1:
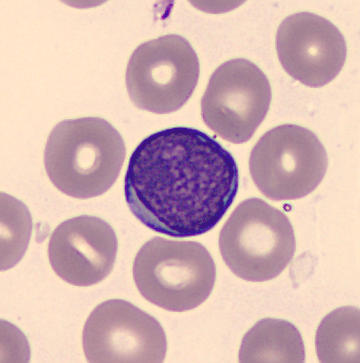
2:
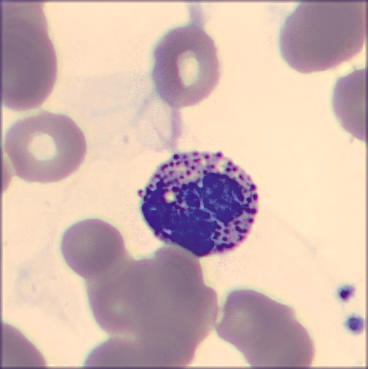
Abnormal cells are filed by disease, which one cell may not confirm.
Separate pictures from peripheral blood smears.
1: chronic lymphocytic leukemia cell
2: basophil